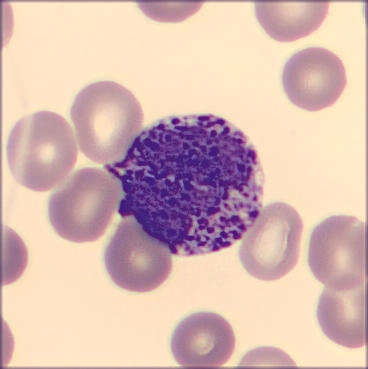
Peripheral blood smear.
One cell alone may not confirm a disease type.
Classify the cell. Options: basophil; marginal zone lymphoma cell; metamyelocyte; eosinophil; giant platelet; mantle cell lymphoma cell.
Basophil.